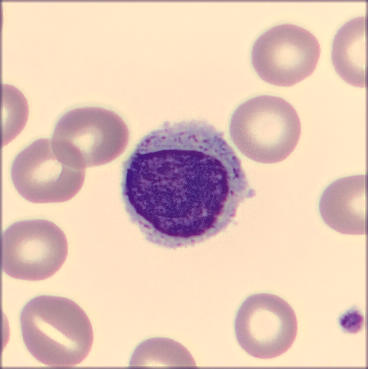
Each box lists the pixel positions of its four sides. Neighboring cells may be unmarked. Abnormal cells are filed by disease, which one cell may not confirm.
Peripheral blood smear.
Large granular lymphocyte: left=118, top=120, right=248, bottom=250